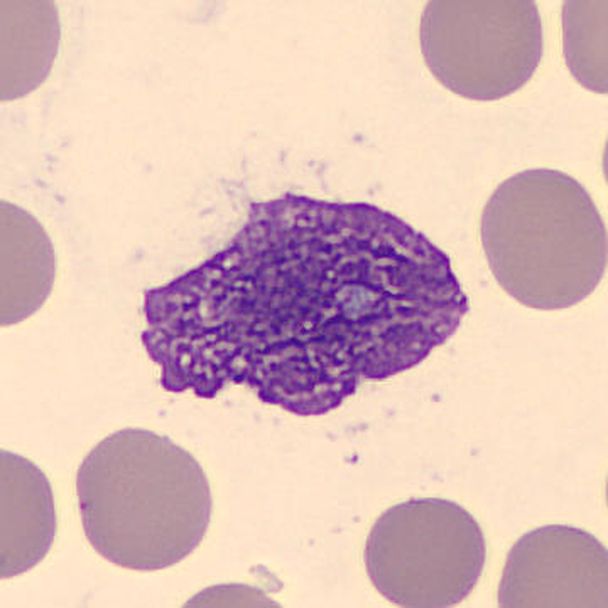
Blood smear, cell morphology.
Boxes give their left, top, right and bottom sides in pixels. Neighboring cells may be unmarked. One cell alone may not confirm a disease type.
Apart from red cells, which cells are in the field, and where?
Lysed cell: left=137, top=191, right=465, bottom=423